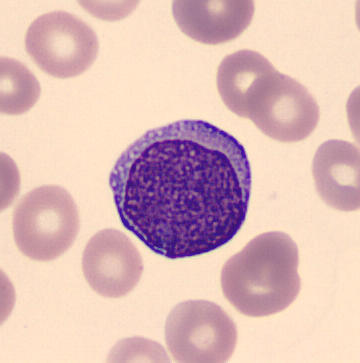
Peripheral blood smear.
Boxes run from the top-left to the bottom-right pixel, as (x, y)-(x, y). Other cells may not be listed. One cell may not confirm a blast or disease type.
Lymphoblast: (107, 116)-(253, 261)